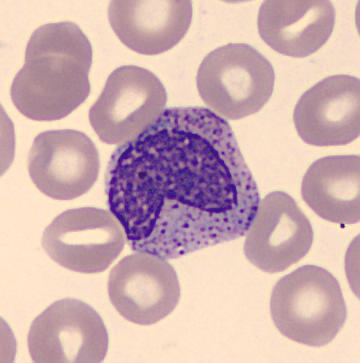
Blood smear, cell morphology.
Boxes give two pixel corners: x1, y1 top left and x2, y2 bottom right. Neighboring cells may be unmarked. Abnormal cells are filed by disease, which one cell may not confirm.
Metamyelocyte: x1=103 y1=106 x2=260 y2=259